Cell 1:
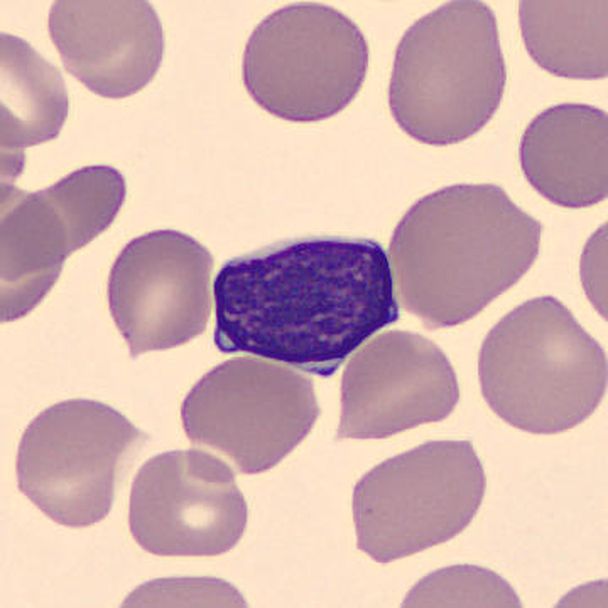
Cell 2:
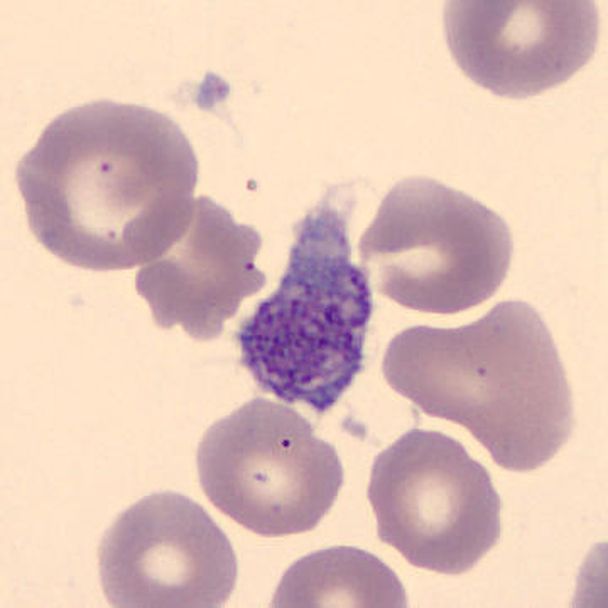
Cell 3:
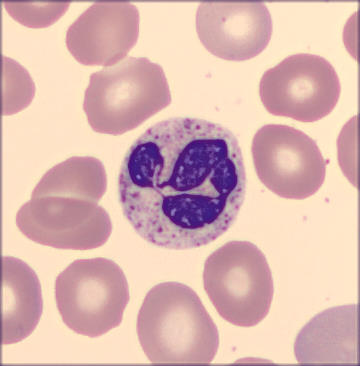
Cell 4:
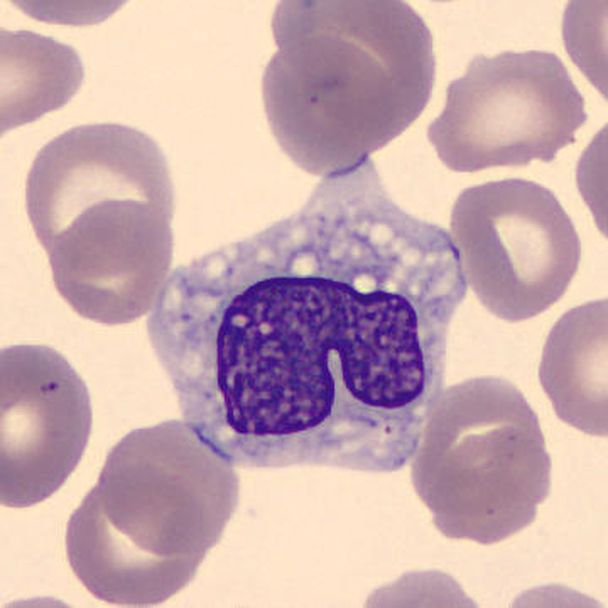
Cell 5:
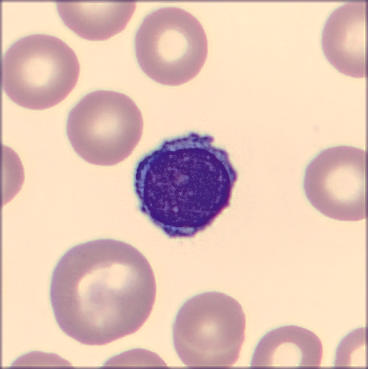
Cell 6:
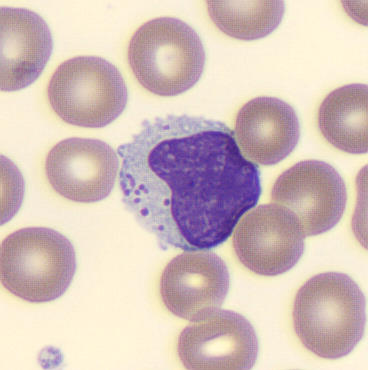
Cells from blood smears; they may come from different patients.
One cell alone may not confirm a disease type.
Cell 1: chronic lymphocytic leukemia cell
Cell 2: giant platelet
Cell 3: neutrophil
Cell 4: monocyte
Cell 5: chronic lymphocytic leukemia cell
Cell 6: large granular lymphocyte